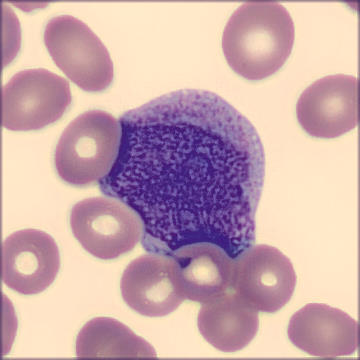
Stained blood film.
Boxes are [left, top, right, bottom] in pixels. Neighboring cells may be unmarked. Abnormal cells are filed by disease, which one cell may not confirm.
Acute promyelocytic leukemia (AML-M3) cell: [99, 88, 265, 298]